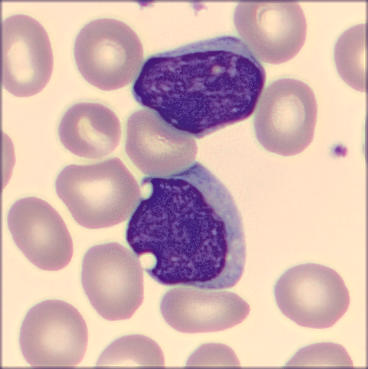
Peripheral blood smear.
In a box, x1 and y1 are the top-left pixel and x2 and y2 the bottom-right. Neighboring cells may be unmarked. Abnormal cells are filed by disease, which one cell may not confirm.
x1=125 y1=160 x2=247 y2=290: chronic lymphocytic leukemia cell
x1=133 y1=31 x2=264 y2=137: chronic lymphocytic leukemia cell